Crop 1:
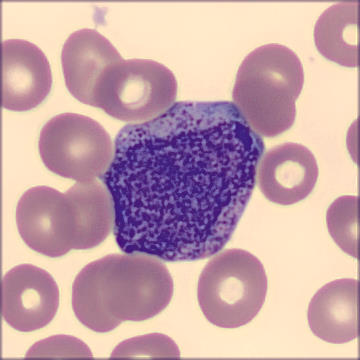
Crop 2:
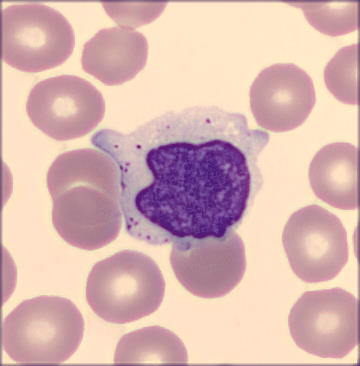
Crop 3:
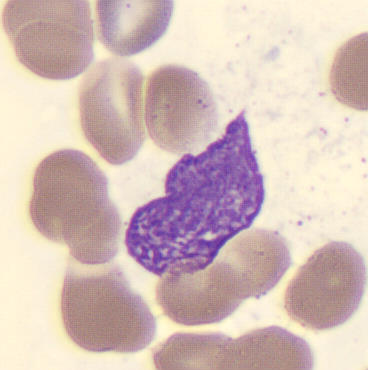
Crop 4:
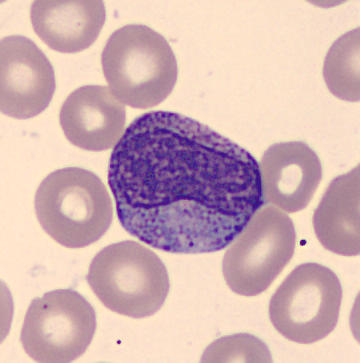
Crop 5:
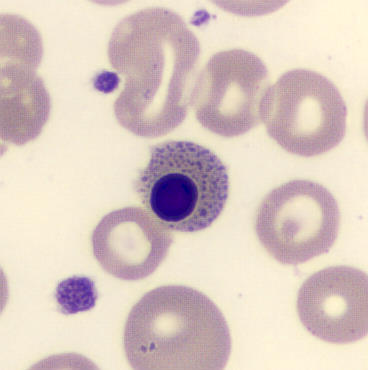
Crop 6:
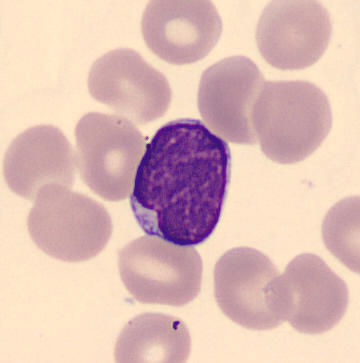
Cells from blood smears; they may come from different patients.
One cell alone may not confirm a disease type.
Crop 1: acute promyelocytic leukemia (AML-M3) cell
Crop 2: large granular lymphocyte
Crop 3: lysed cell
Crop 4: metamyelocyte
Crop 5: erythroblast
Crop 6: chronic lymphocytic leukemia cell